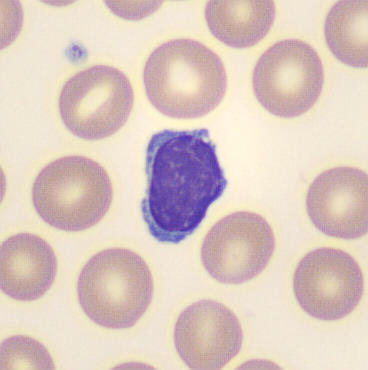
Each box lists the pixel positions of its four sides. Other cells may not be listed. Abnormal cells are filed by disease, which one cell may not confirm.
Peripheral blood smear.
Chronic lymphocytic leukemia cell: left=139, top=122, right=228, bottom=245